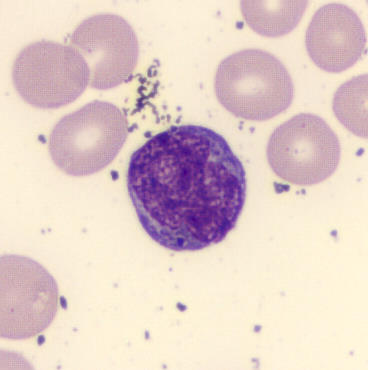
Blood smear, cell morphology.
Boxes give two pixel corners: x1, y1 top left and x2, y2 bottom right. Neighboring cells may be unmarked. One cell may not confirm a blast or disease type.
Lymphoblast: x1=125 y1=122 x2=250 y2=254